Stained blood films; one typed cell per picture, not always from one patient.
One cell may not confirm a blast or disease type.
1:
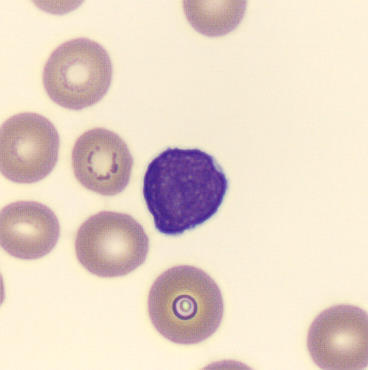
Follicular lymphoma cell.
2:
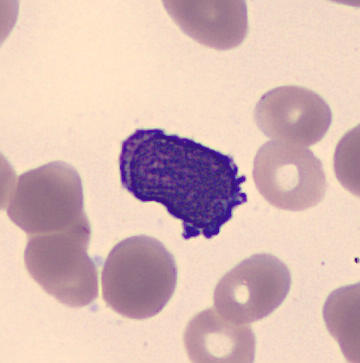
Acute promyelocytic leukemia (AML-M3) cell.